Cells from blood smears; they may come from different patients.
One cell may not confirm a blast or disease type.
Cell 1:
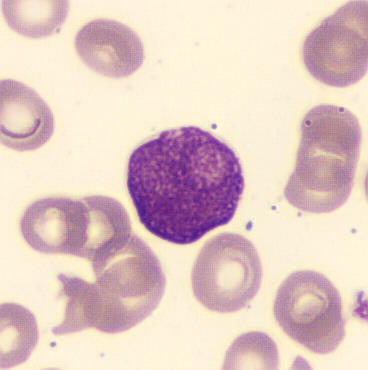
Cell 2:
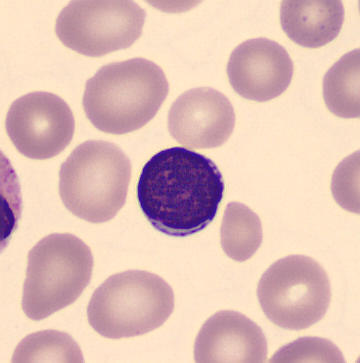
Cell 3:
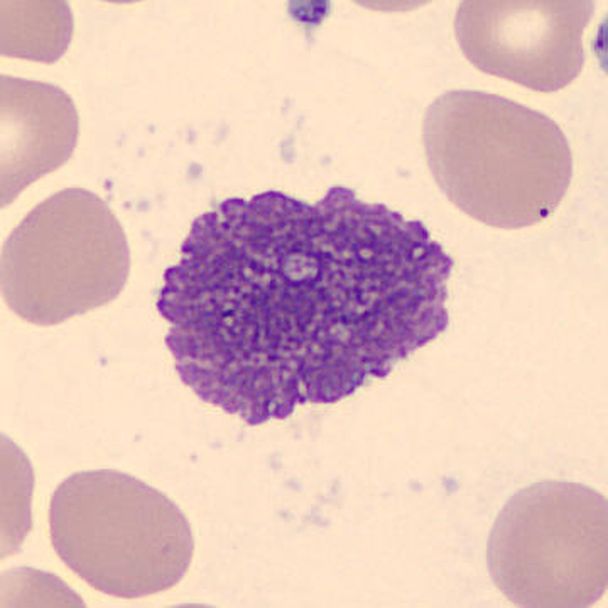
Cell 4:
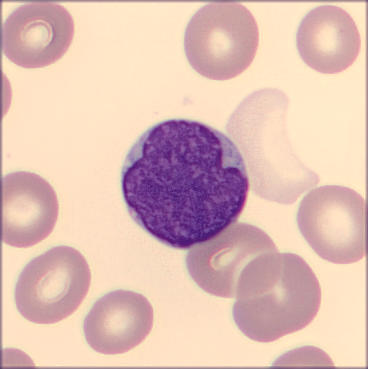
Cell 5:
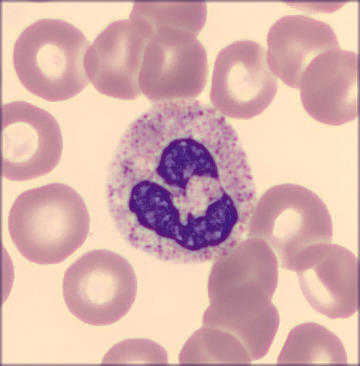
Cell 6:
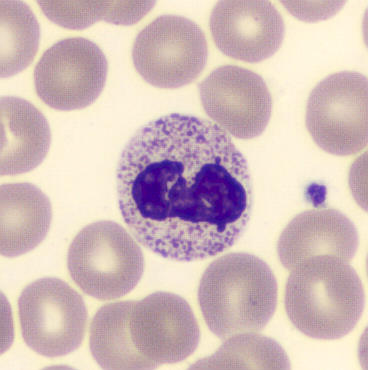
Cell 1: lymphoblast
Cell 2: chronic lymphocytic leukemia cell
Cell 3: lysed cell
Cell 4: lymphoblast
Cell 5: neutrophil
Cell 6: neutrophil